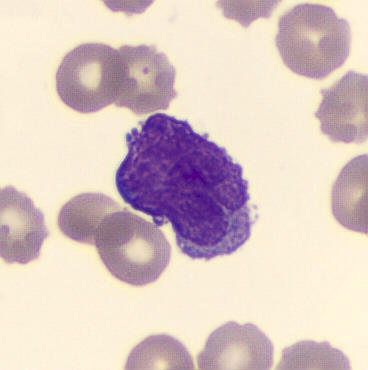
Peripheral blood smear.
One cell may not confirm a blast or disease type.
Acute promyelocytic leukemia (AML-M3) cell.